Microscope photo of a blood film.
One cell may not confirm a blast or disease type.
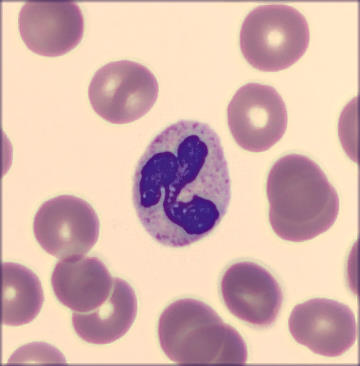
Neutrophil.